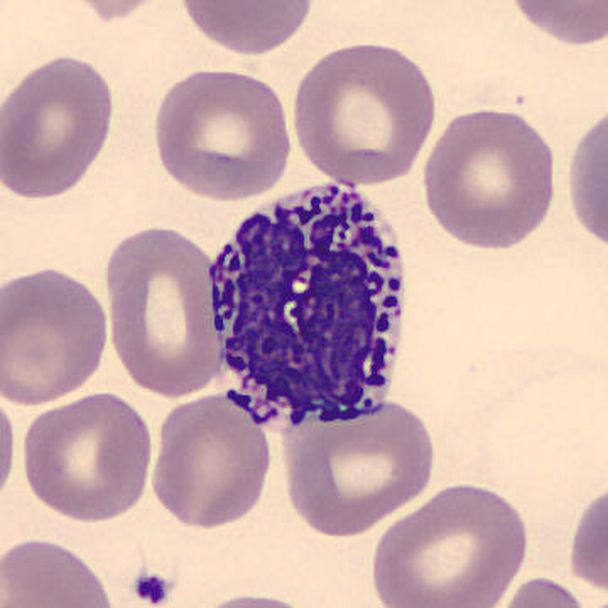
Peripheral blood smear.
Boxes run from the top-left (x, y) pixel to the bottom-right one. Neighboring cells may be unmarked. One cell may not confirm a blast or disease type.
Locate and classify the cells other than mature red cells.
Basophil: (167, 176) to (415, 420)